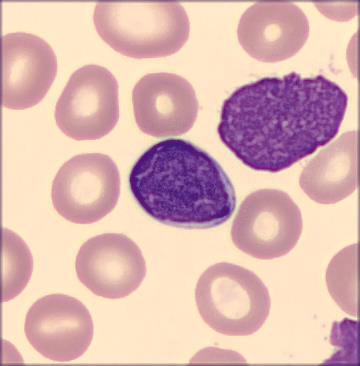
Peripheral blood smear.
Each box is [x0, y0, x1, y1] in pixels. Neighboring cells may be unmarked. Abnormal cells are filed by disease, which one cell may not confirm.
[126, 136, 236, 230]: chronic lymphocytic leukemia cell
[312, 318, 359, 366]: chronic lymphocytic leukemia cell